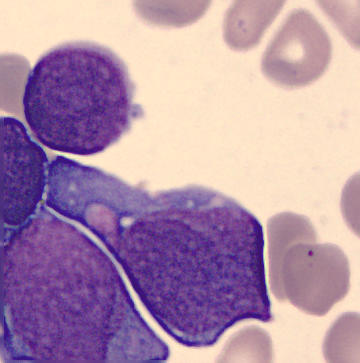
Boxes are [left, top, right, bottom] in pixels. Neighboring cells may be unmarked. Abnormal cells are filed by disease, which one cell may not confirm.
Stained blood film.
3 cells are marked: myeloblast (3).
[6, 209, 113, 363]: myeloblast
[13, 56, 134, 146]: myeloblast
[119, 184, 271, 347]: myeloblast